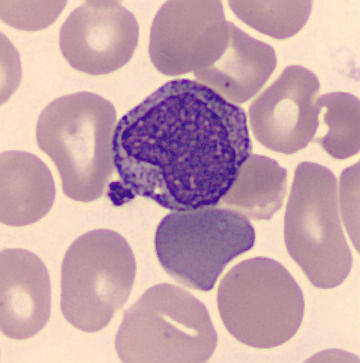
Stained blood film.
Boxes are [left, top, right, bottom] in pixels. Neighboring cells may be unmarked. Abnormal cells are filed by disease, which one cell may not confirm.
Myelocyte: [110, 79, 251, 213]